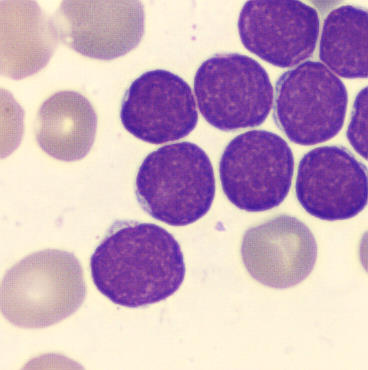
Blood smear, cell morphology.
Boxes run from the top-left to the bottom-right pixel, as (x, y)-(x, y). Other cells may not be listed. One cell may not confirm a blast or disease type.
7 cells are marked: follicular lymphoma cell (7).
(88, 217)-(187, 310): follicular lymphoma cell
(117, 67)-(199, 144): follicular lymphoma cell
(139, 147)-(214, 224): follicular lymphoma cell
(192, 51)-(273, 131): follicular lymphoma cell
(211, 122)-(296, 214): follicular lymphoma cell
(277, 63)-(345, 133): follicular lymphoma cell
(292, 145)-(360, 227): follicular lymphoma cell